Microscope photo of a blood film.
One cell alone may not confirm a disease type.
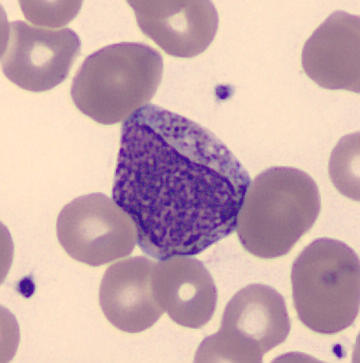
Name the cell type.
Myelocyte.